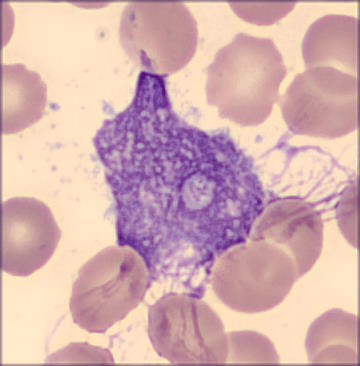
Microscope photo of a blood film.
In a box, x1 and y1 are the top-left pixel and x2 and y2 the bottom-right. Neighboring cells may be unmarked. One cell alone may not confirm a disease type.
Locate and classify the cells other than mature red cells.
Lysed cell: x1=91 y1=71 x2=262 y2=291